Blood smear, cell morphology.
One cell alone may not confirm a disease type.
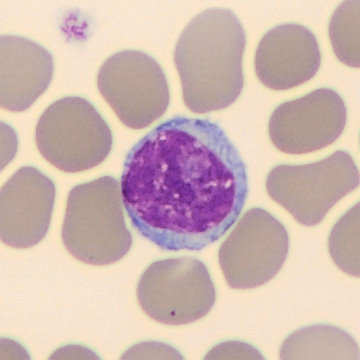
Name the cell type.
The cell is a lymphocyte.